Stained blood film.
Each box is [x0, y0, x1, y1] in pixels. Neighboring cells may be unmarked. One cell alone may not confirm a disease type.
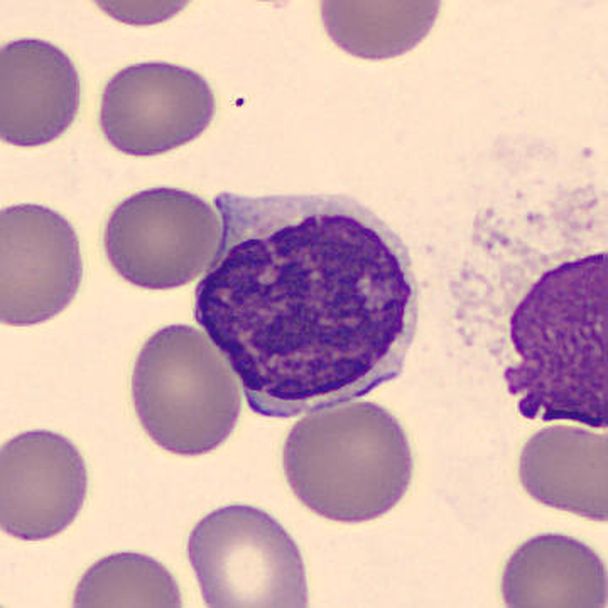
[192, 191, 421, 421]: marginal zone lymphoma cell